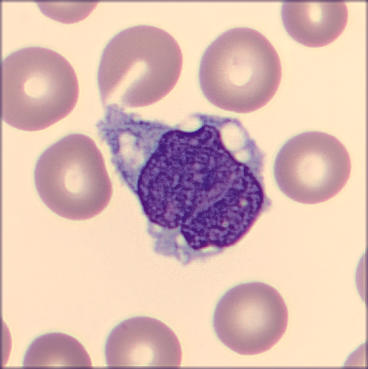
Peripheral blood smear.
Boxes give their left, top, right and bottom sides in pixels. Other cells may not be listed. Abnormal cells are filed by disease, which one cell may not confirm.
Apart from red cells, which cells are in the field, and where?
Monocyte: left=100, top=106, right=266, bottom=267